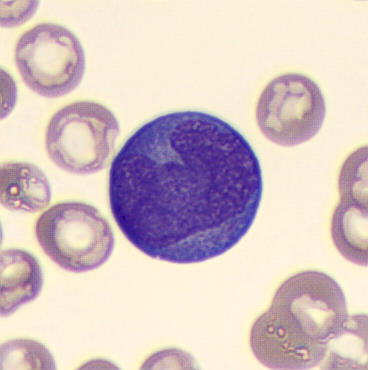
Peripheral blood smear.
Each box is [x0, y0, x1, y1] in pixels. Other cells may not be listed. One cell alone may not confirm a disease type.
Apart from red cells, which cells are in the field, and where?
Acute promyelocytic leukemia (AML-M3) cell: [105, 105, 268, 267]